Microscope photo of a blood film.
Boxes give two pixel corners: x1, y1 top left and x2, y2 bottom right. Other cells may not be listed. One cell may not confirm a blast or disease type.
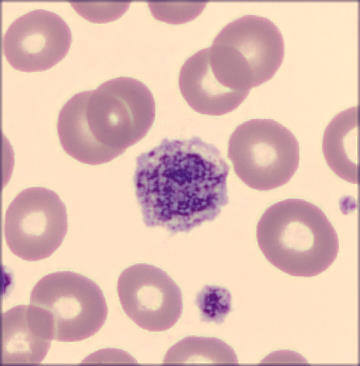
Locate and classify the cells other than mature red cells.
Giant platelet: x1=131 y1=134 x2=229 y2=235